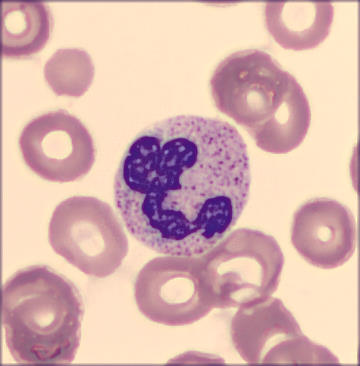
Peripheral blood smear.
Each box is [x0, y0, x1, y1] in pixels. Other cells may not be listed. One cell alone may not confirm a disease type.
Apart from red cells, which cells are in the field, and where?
Neutrophil: [112, 114, 253, 260]